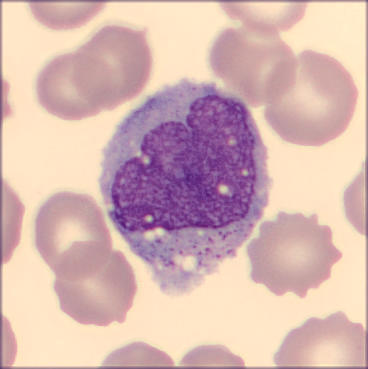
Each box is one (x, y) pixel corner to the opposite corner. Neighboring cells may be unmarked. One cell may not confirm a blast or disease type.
Stained blood film.
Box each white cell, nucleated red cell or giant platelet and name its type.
Monocyte: (100, 79) to (270, 296)